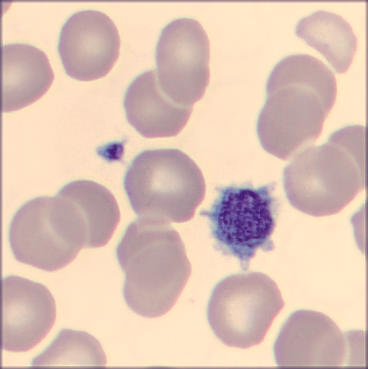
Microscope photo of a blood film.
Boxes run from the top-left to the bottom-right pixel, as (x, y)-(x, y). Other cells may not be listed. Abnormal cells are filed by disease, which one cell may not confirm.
Giant platelet: (205, 181)-(277, 261)